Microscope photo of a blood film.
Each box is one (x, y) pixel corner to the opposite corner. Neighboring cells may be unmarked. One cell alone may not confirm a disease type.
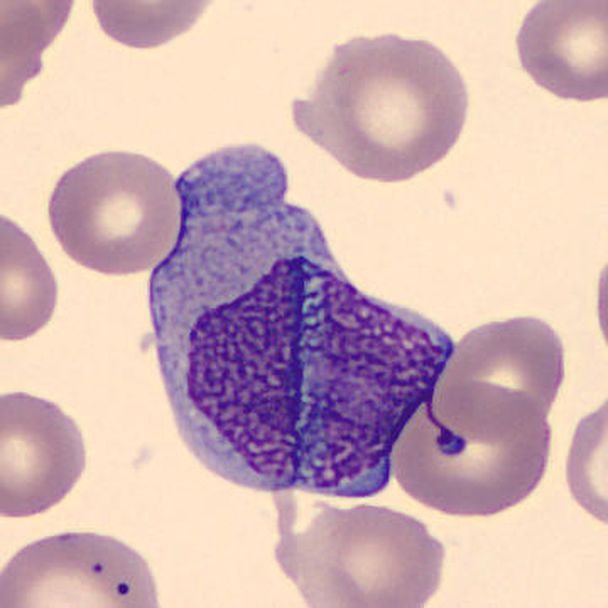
(144, 141) to (448, 504): myeloblast